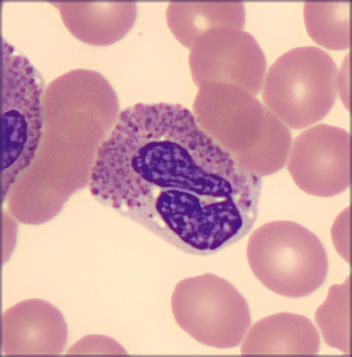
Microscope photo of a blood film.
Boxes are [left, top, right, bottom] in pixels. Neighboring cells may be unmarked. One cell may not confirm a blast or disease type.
[0, 27, 43, 218]: eosinophil
[88, 101, 258, 258]: eosinophil